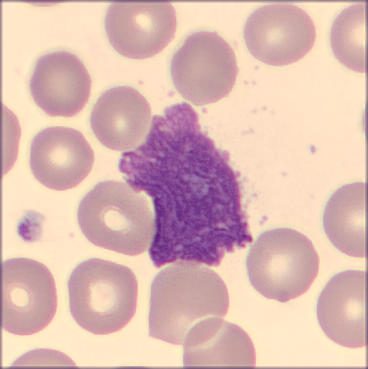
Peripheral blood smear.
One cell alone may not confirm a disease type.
Lysed cell.